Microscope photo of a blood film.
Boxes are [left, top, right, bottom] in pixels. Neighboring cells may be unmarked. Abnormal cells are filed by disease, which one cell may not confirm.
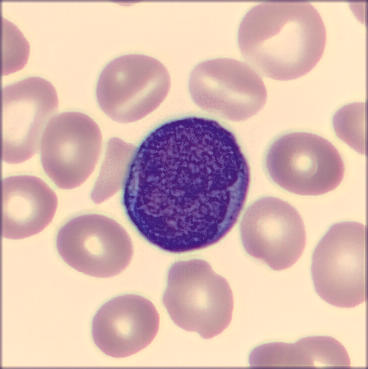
Acute promyelocytic leukemia (AML-M3) cell: [115, 111, 248, 256]